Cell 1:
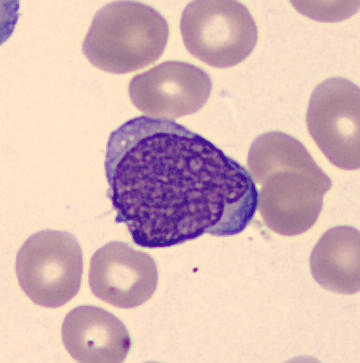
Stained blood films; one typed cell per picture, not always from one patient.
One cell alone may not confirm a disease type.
Lymphoblast.
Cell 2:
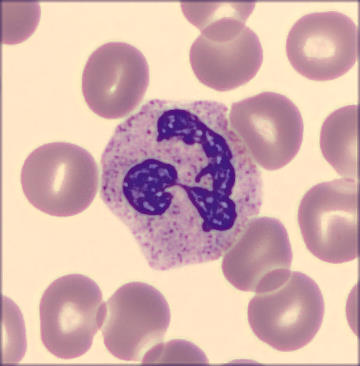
Neutrophil.